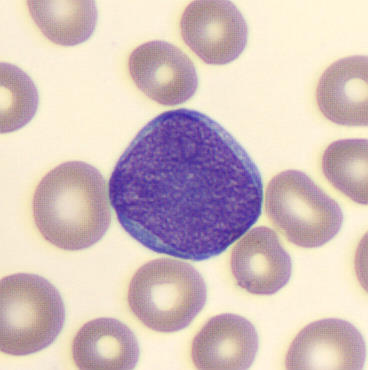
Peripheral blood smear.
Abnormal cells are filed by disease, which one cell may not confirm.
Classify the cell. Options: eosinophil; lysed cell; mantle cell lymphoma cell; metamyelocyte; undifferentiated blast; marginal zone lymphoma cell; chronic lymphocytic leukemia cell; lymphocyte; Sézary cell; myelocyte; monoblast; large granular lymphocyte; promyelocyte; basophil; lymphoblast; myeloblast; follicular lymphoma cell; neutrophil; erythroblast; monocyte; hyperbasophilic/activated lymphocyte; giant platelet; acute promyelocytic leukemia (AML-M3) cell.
This is a myeloblast.